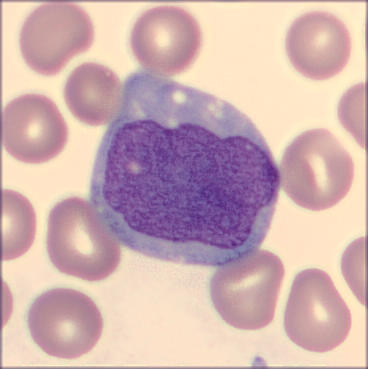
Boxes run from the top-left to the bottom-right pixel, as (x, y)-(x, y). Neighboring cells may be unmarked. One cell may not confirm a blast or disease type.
Blood smear, cell morphology.
Monoblast: (86, 71)-(278, 268)